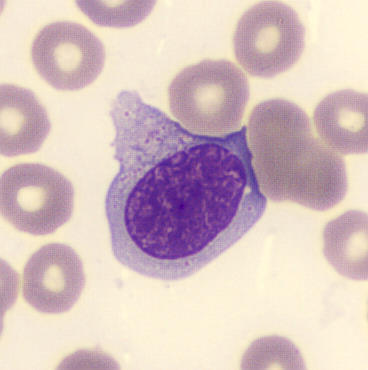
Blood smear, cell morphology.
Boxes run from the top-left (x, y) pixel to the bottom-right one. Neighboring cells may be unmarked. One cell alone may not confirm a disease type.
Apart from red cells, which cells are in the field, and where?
Hyperbasophilic/activated lymphocyte: (101, 98) to (266, 282)